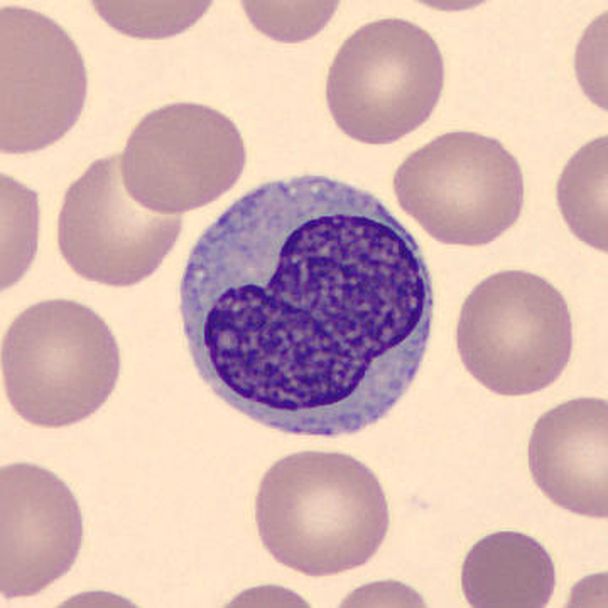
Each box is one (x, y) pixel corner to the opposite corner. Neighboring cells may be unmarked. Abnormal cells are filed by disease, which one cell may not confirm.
Stained blood film.
Monocyte: (178, 173) to (437, 440)